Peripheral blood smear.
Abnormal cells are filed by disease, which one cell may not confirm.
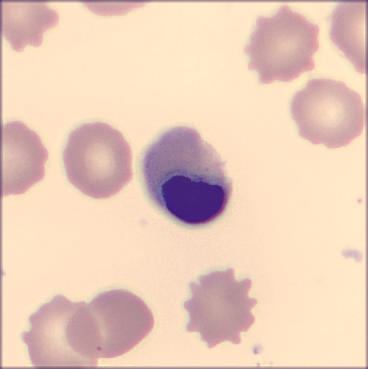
Erythroblast.